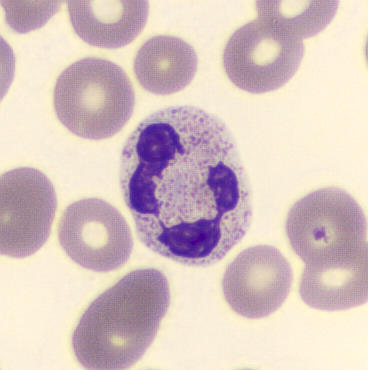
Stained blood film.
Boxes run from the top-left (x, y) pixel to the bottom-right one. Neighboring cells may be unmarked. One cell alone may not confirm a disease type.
Neutrophil: (118, 105) to (256, 268)